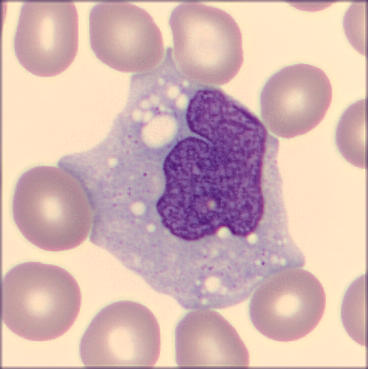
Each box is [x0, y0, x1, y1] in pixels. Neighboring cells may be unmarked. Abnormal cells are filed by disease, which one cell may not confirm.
Microscope photo of a blood film.
Monocyte: [62, 62, 303, 310]